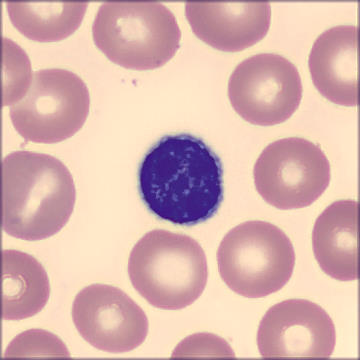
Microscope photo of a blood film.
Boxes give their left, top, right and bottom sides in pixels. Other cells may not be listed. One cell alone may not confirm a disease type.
Chronic lymphocytic leukemia cell: left=135, top=130, right=226, bottom=226